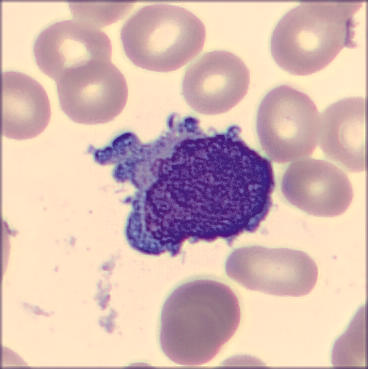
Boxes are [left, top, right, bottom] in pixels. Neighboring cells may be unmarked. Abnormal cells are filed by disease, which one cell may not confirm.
Blood smear, cell morphology.
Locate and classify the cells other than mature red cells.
Acute promyelocytic leukemia (AML-M3) cell: [98, 113, 278, 258]